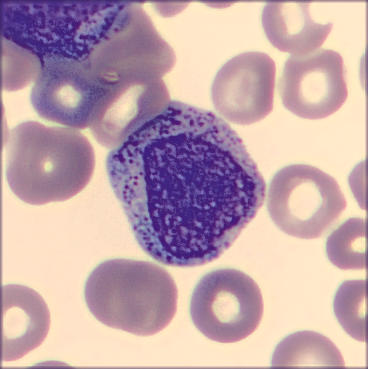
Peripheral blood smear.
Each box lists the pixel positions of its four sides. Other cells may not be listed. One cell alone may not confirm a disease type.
Myelocyte: left=105, top=101, right=265, bottom=268